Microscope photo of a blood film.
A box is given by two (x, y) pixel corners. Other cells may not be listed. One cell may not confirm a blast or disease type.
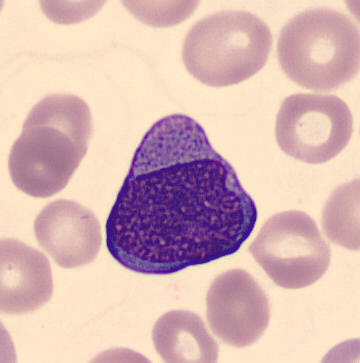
(102, 113)-(257, 275): myeloblast